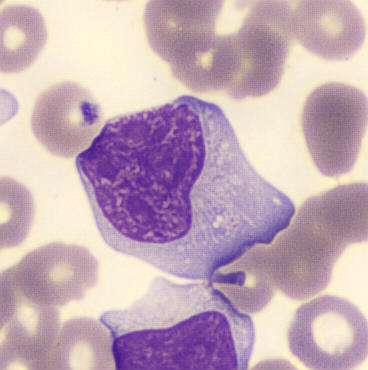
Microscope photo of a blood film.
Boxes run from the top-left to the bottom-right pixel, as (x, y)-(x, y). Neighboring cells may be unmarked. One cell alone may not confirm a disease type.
Hyperbasophilic/activated lymphocyte: (78, 94)-(289, 284)